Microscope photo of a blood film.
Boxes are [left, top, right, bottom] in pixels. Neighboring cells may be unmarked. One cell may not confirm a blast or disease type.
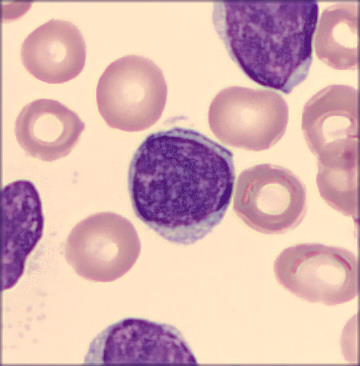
[126, 123, 235, 245]: chronic lymphocytic leukemia cell
[211, 0, 316, 92]: chronic lymphocytic leukemia cell